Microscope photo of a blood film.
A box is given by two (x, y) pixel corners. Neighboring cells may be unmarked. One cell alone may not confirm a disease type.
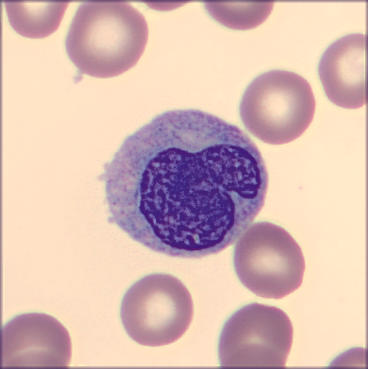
(102, 105)-(269, 259): monocyte